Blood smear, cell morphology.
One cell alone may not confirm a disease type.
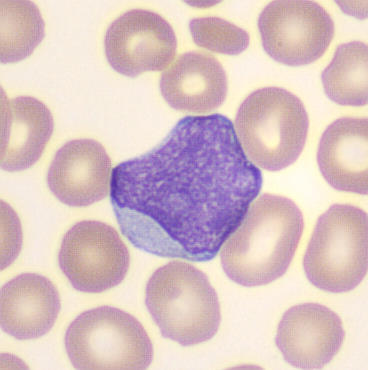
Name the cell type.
Undifferentiated blast.